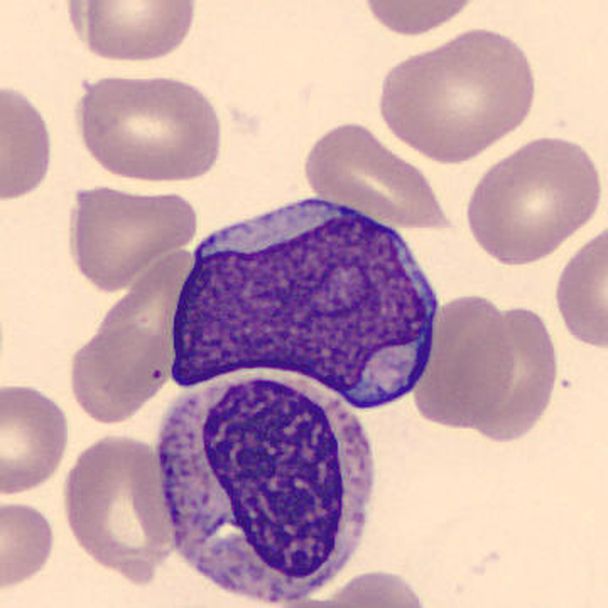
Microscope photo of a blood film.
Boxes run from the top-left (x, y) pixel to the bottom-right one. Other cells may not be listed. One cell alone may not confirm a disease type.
(155, 173) to (423, 405): myeloblast